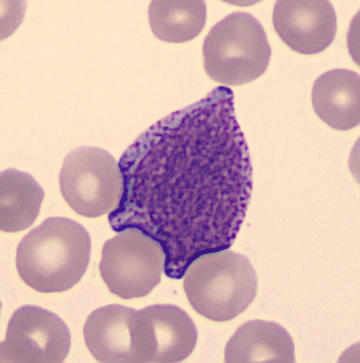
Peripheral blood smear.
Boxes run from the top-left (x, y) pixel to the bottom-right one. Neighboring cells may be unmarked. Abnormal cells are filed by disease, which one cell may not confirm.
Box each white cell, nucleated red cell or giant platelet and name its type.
Myelocyte: (108, 86) to (254, 281)